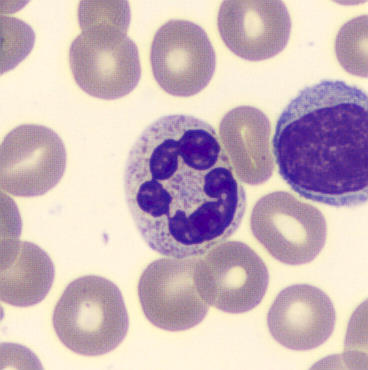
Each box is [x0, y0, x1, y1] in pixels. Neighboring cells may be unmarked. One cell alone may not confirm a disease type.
Stained blood film.
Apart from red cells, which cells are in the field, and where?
Neutrophil: [124, 111, 245, 261]
Lymphocyte: [272, 78, 367, 210]